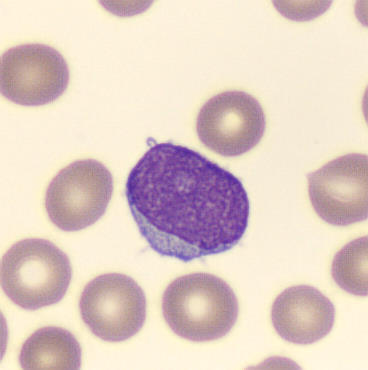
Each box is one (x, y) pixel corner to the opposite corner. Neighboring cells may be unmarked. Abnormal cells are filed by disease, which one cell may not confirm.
Microscope photo of a blood film.
(123, 137) to (252, 262): undifferentiated blast